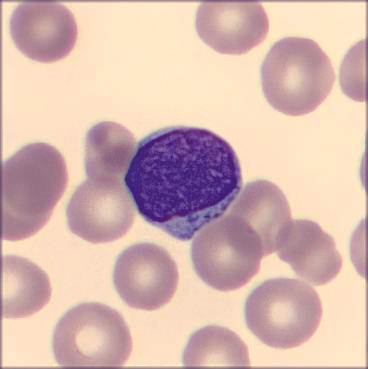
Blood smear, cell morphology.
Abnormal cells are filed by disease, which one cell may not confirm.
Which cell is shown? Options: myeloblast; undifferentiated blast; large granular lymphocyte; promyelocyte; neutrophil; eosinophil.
Myeloblast.